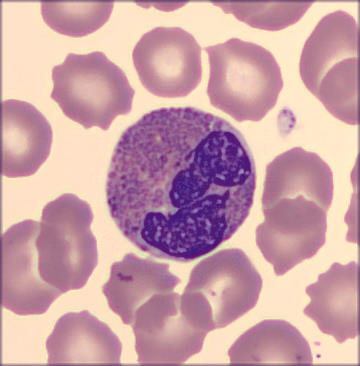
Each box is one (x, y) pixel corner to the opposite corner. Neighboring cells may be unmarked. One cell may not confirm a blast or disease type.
Stained blood film.
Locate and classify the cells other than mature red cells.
Eosinophil: (103, 105) to (257, 263)